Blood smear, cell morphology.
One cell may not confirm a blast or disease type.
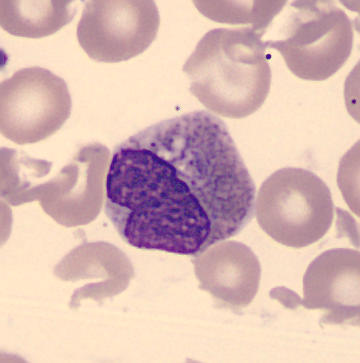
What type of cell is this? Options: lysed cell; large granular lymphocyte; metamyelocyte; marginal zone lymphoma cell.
This is a metamyelocyte.